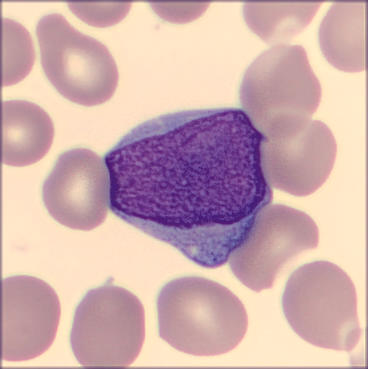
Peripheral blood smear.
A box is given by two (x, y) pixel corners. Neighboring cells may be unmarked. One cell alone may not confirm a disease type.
Myeloblast: (100, 105)-(272, 268)